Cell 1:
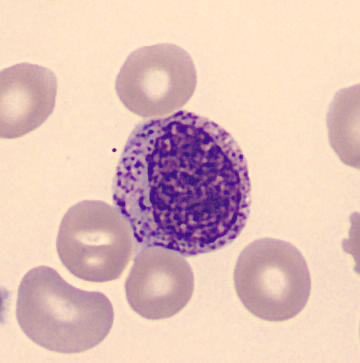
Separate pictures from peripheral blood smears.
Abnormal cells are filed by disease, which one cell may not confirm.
Myelocyte.
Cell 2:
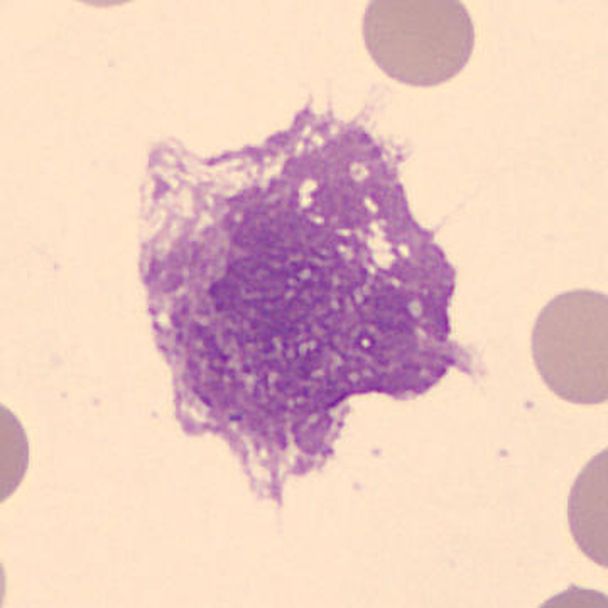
Lysed cell.
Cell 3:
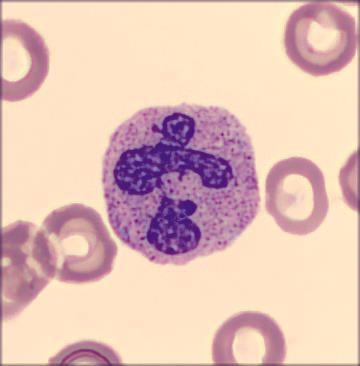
Neutrophil.
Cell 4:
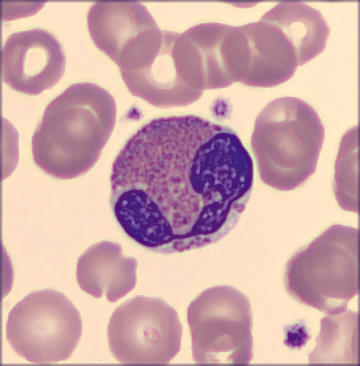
Eosinophil.
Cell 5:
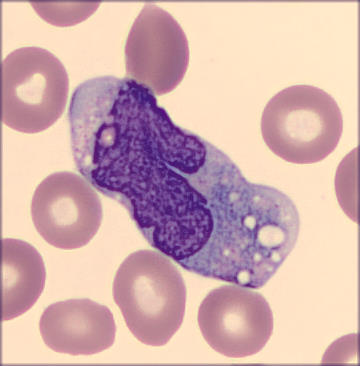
Monocyte.
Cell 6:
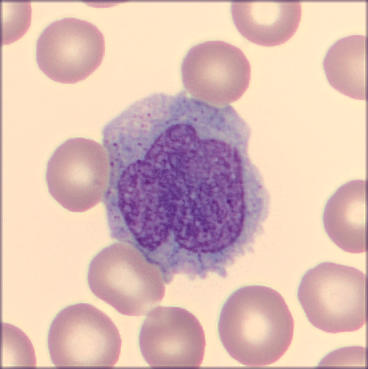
Monocyte.